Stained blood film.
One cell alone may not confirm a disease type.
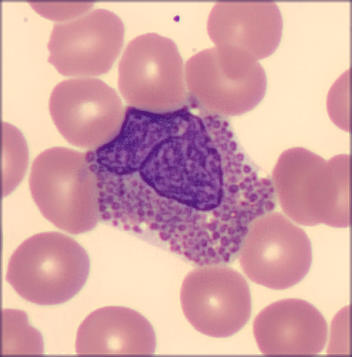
Eosinophil.